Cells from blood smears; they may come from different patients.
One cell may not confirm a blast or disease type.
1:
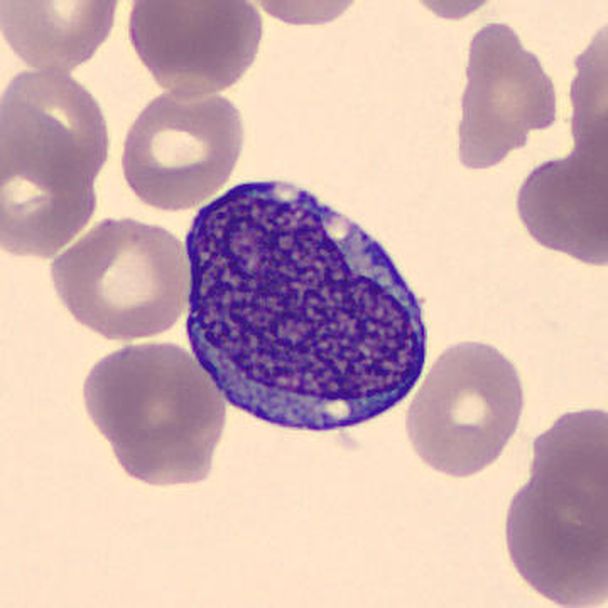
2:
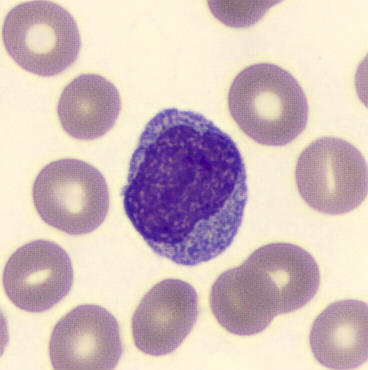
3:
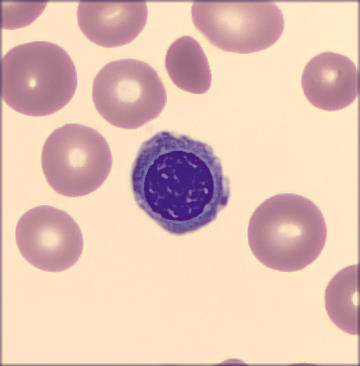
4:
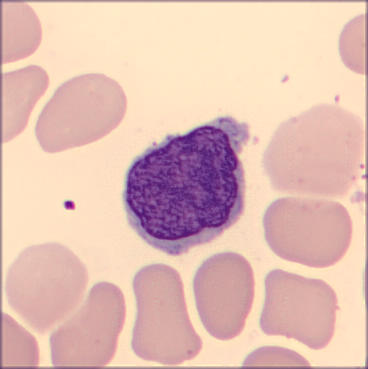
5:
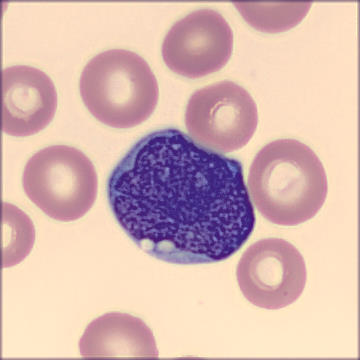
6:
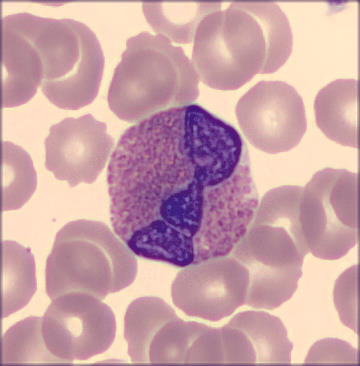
1: myeloblast
2: monocyte
3: erythroblast
4: Sézary cell
5: undifferentiated blast
6: eosinophil